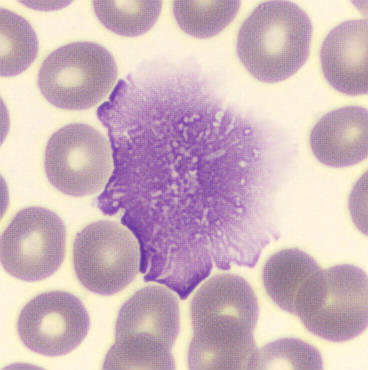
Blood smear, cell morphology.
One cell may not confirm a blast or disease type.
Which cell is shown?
Lysed cell.